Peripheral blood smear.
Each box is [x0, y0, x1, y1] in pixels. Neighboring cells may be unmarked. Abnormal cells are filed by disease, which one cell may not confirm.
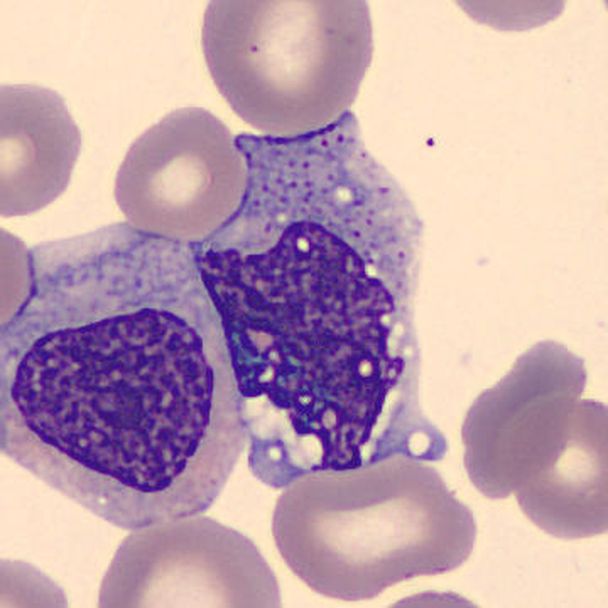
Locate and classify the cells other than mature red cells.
Lymphocyte: [2, 225, 250, 529]
Monocyte: [197, 105, 437, 489]